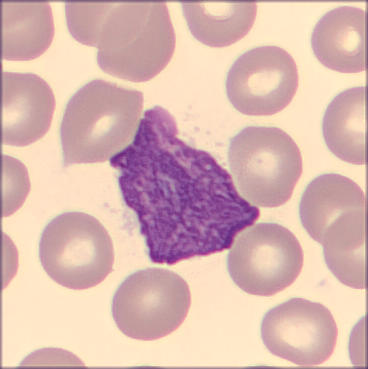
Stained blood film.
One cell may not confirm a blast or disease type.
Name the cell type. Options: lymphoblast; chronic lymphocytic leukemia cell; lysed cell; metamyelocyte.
Lysed cell.